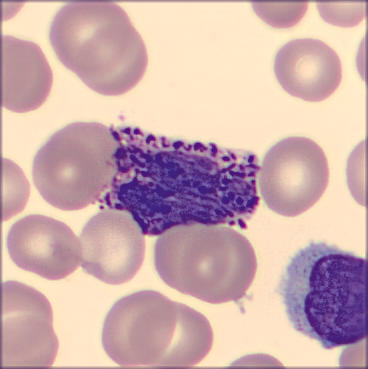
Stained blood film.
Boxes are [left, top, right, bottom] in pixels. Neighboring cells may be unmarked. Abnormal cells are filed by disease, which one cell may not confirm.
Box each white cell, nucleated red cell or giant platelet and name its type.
Basophil: [105, 125, 261, 238]
Lymphocyte: [277, 227, 362, 365]